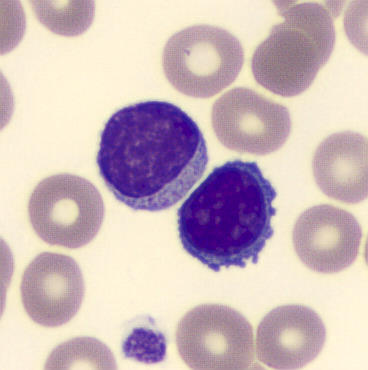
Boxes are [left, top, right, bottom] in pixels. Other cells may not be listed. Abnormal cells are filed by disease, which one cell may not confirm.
Peripheral blood smear.
[95, 97, 209, 213]: lymphocyte
[177, 156, 278, 272]: lymphocyte